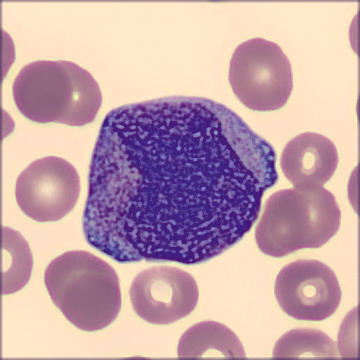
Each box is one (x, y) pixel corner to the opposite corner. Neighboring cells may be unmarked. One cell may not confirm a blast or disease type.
Microscope photo of a blood film.
Acute promyelocytic leukemia (AML-M3) cell: (79, 94) to (277, 267)